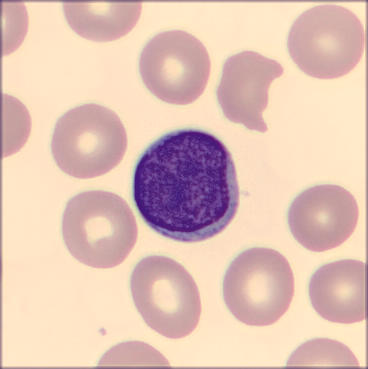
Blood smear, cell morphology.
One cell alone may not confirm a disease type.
Cell type: chronic lymphocytic leukemia cell.